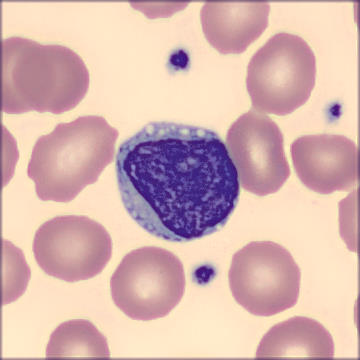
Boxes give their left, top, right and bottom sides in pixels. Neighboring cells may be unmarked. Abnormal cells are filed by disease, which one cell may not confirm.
Blood smear, cell morphology.
Chronic lymphocytic leukemia cell: left=113, top=117, right=241, bottom=244